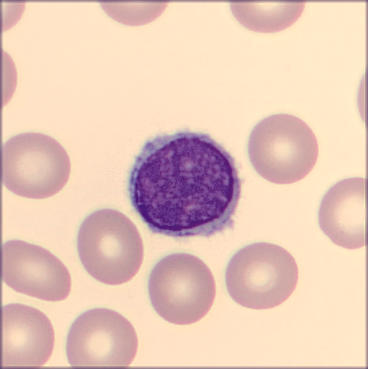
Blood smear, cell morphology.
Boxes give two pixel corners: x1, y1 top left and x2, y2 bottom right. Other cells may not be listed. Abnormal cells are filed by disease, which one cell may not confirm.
Marginal zone lymphoma cell: x1=127 y1=128 x2=242 y2=241